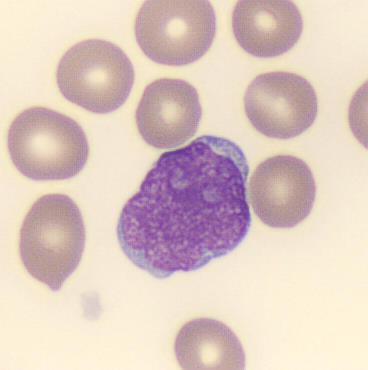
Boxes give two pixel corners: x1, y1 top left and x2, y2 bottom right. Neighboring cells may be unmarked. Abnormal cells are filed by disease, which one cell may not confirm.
Blood smear, cell morphology.
Undifferentiated blast: x1=114 y1=134 x2=256 y2=280